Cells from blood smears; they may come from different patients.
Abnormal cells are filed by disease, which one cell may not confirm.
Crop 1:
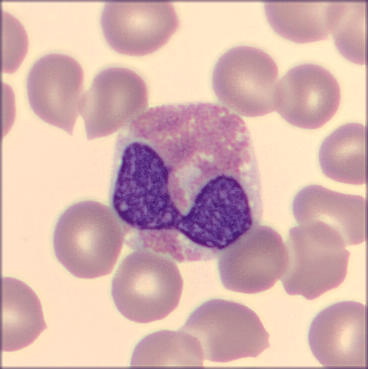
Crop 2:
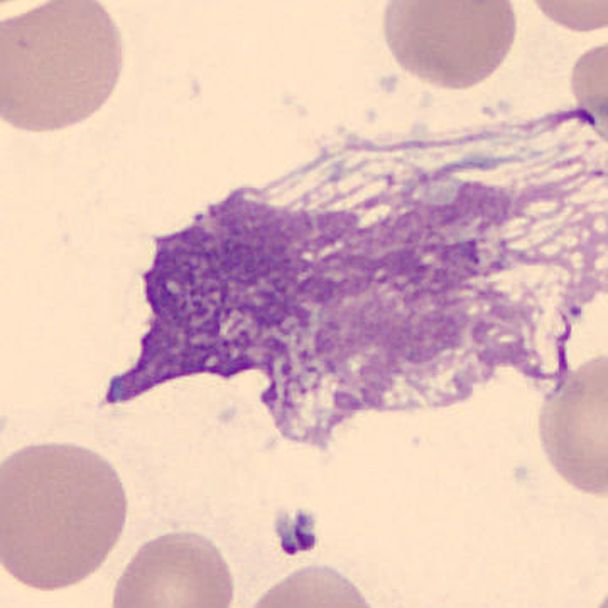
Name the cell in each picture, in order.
Crop 1: eosinophil
Crop 2: lysed cell